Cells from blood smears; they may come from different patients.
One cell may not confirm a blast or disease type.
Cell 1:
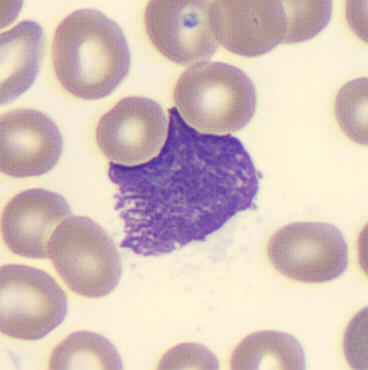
Lysed cell.
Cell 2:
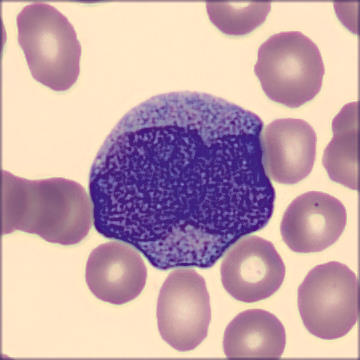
Acute promyelocytic leukemia (AML-M3) cell.